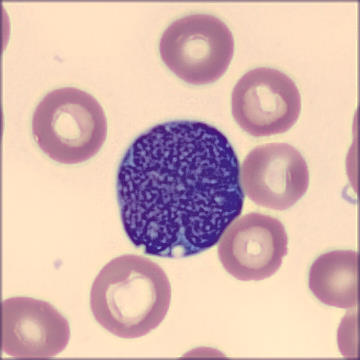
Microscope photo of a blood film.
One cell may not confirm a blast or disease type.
Classified as an undifferentiated blast.